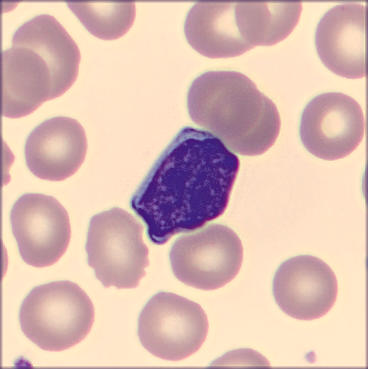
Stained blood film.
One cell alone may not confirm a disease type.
This is a chronic lymphocytic leukemia cell.